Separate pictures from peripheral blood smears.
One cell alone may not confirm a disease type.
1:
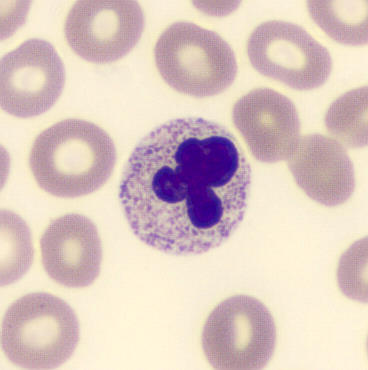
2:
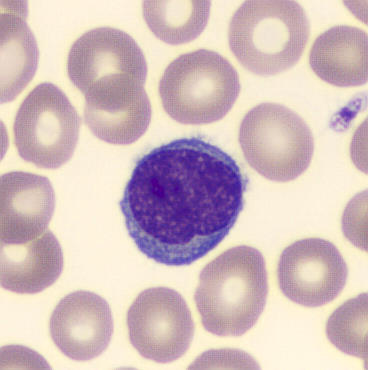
1: neutrophil
2: marginal zone lymphoma cell